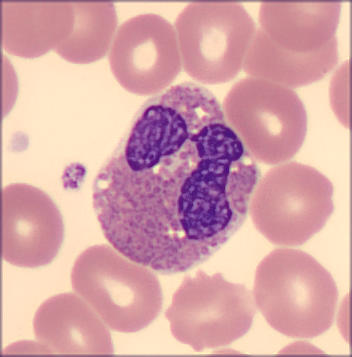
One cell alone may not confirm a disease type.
Stained blood film.
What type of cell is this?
Eosinophil.